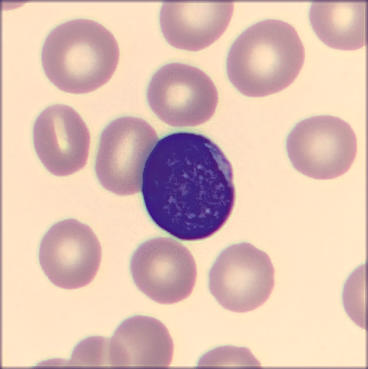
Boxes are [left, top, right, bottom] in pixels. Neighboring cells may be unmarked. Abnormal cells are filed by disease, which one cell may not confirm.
Microscope photo of a blood film.
[140, 129, 237, 241]: lymphoblast